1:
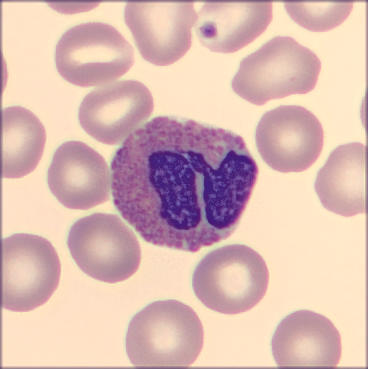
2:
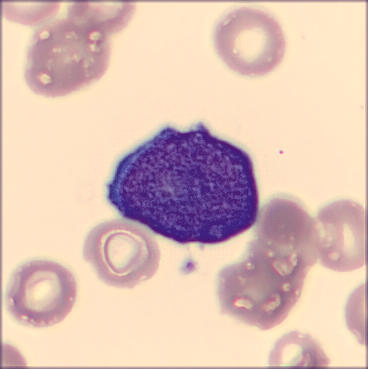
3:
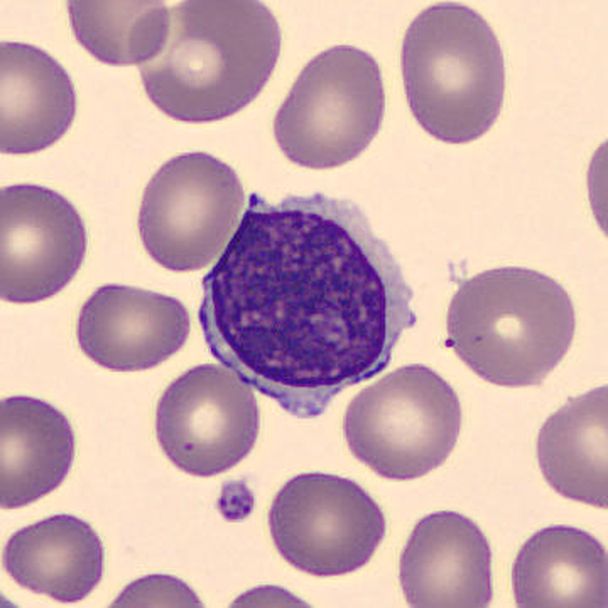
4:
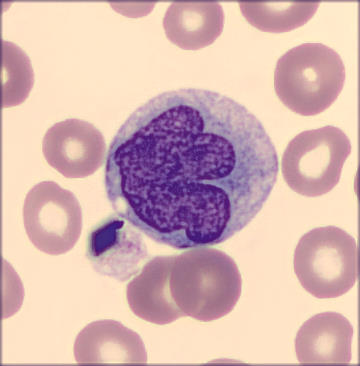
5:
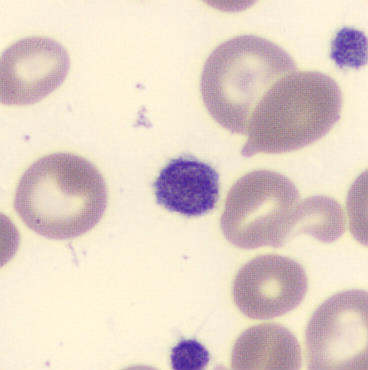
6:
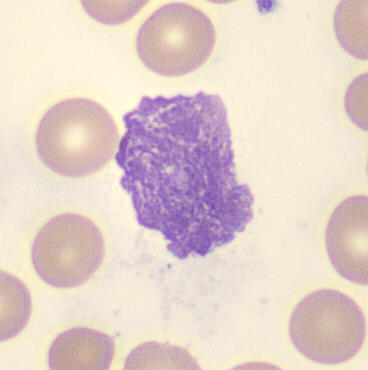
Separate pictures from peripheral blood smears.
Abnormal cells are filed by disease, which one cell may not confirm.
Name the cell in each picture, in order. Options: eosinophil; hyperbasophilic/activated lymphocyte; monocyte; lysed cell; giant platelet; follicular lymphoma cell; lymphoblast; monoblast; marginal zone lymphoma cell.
1: eosinophil
2: lymphoblast
3: marginal zone lymphoma cell
4: monocyte
5: giant platelet
6: lysed cell